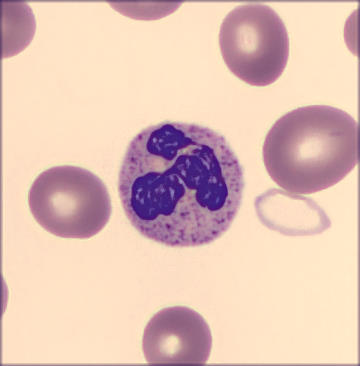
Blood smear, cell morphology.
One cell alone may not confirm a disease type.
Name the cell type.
Neutrophil.